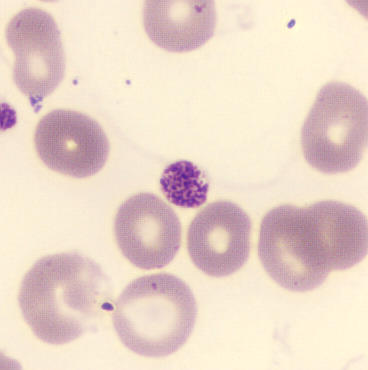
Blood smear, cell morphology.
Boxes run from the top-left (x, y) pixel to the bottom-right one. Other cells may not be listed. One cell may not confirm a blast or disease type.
(145, 154) to (213, 221): giant platelet